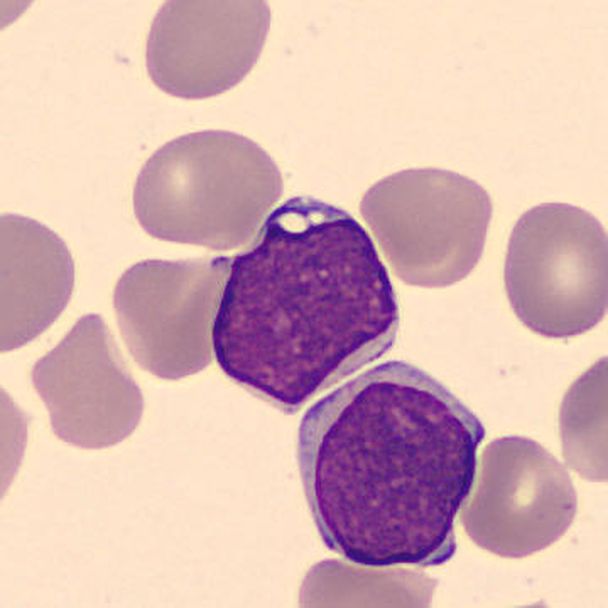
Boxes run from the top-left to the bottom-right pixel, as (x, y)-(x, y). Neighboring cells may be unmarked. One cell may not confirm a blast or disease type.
Microscope photo of a blood film.
(211, 193)-(400, 410): marginal zone lymphoma cell
(296, 359)-(484, 570): marginal zone lymphoma cell